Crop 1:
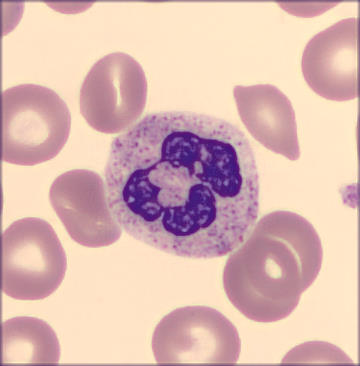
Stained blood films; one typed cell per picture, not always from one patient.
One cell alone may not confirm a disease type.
Neutrophil.
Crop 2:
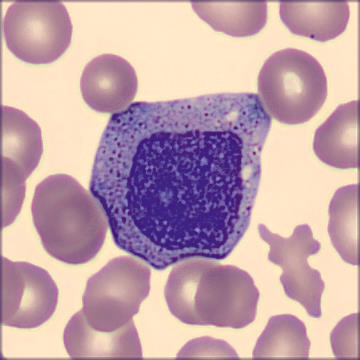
Acute promyelocytic leukemia (AML-M3) cell.
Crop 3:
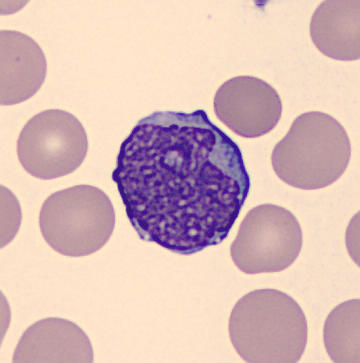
Mantle cell lymphoma cell.